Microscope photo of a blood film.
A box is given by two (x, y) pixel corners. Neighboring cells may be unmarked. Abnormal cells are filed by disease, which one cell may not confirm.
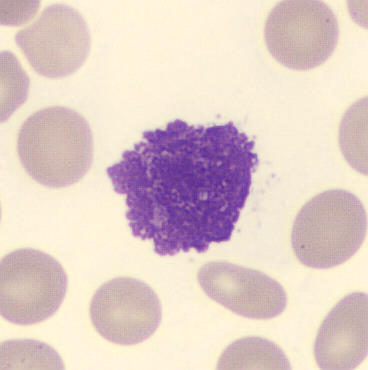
Lysed cell: (105, 116)-(261, 260)